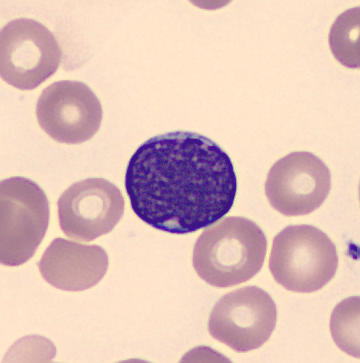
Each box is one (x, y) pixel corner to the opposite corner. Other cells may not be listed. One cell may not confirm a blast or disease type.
Blood smear, cell morphology.
(123, 128) to (237, 236): lymphoblast